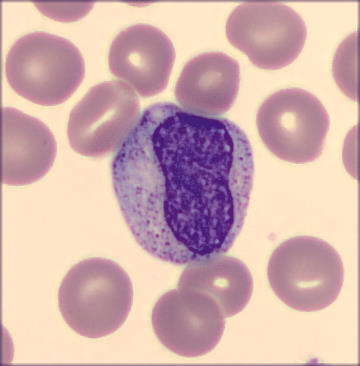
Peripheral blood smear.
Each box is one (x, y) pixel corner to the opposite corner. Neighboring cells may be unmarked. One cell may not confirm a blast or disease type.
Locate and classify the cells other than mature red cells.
Metamyelocyte: (109, 102) to (255, 266)